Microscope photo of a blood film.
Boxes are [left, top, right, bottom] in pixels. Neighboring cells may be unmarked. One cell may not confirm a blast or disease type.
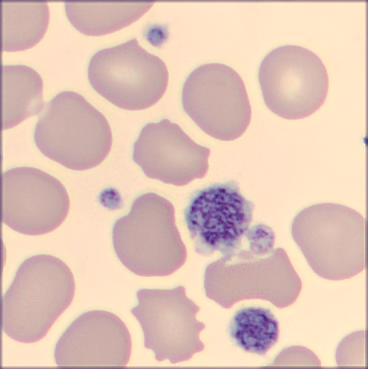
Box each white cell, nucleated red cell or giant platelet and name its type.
Giant platelet: [181, 183, 254, 258]